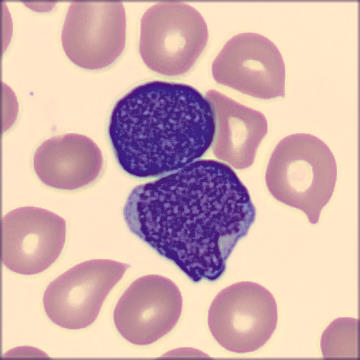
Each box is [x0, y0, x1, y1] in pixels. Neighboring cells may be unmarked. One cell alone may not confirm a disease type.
Microscope photo of a blood film.
Undifferentiated blast: [108, 80, 218, 179]
Undifferentiated blast: [122, 157, 257, 284]